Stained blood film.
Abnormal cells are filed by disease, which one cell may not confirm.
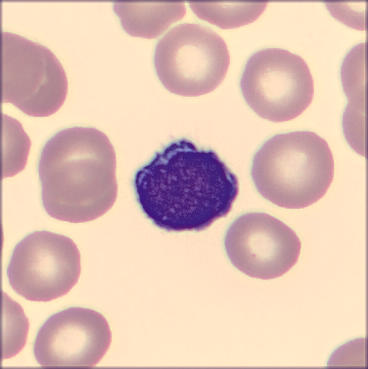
Chronic lymphocytic leukemia cell.